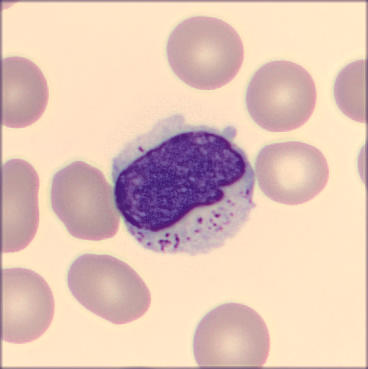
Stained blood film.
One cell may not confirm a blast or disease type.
Classified as a large granular lymphocyte.